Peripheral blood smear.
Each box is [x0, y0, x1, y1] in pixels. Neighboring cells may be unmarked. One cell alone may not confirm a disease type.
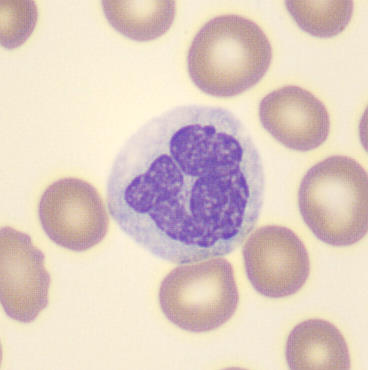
[103, 100, 267, 265]: neutrophil